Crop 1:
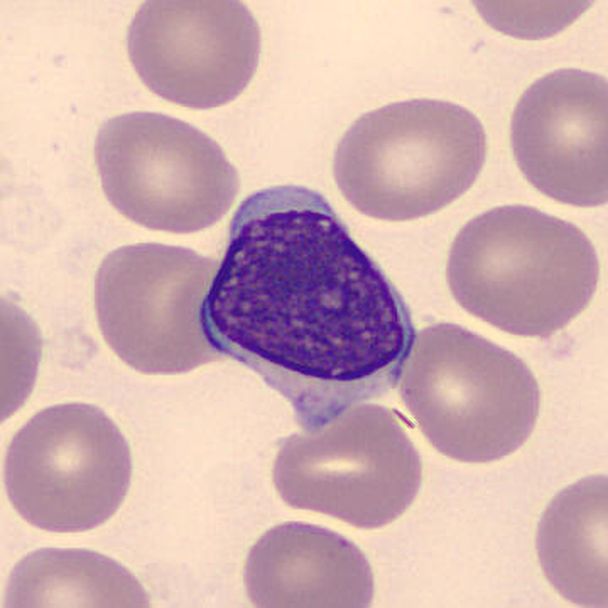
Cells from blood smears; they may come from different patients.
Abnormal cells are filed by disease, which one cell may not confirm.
Marginal zone lymphoma cell.
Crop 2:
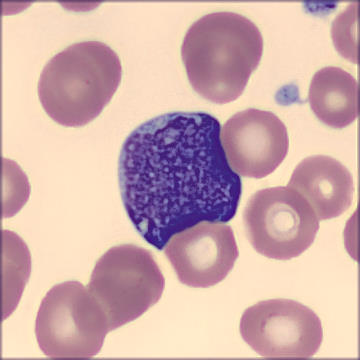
Undifferentiated blast.